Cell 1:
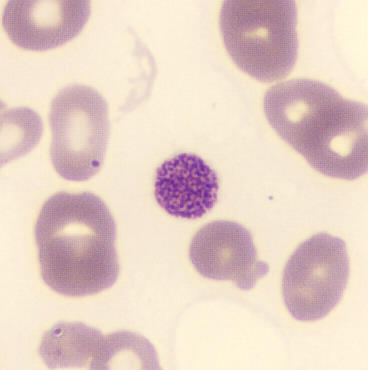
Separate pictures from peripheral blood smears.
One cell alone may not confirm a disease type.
Giant platelet.
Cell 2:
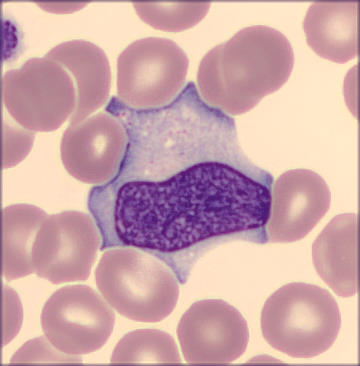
Hyperbasophilic/activated lymphocyte.